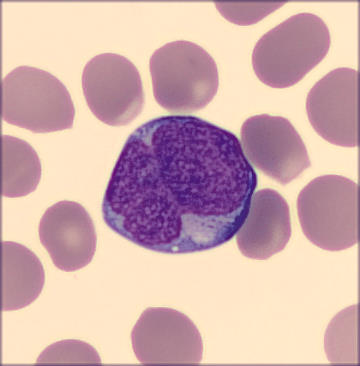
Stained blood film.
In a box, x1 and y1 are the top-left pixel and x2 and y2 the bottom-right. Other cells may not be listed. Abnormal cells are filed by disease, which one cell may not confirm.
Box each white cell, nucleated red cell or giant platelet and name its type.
Follicular lymphoma cell: x1=98 y1=114 x2=255 y2=257